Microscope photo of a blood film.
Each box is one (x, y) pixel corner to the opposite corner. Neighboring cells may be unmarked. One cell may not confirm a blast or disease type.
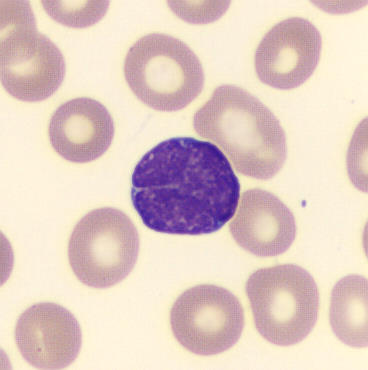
Mantle cell lymphoma cell: (128, 134) to (241, 238)